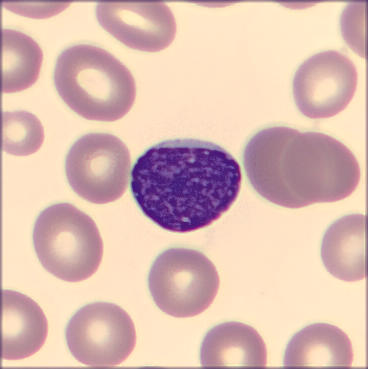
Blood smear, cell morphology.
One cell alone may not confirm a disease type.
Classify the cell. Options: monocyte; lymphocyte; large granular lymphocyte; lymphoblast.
Lymphoblast.